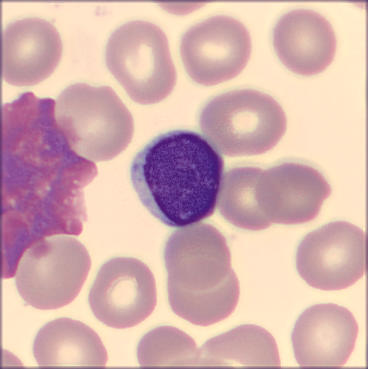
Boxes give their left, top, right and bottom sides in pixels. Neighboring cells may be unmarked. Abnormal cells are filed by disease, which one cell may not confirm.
Blood smear, cell morphology.
Lysed cell: left=0, top=89, right=88, bottom=244
Chronic lymphocytic leukemia cell: left=129, top=126, right=224, bottom=227